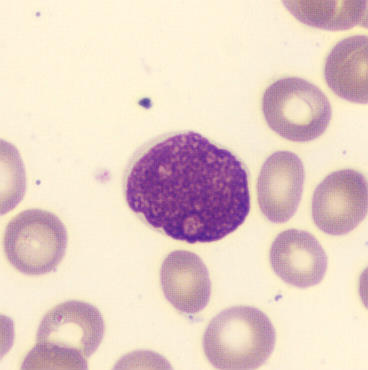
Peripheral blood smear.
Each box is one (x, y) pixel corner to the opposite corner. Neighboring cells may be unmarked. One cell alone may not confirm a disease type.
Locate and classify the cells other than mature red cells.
Lymphoblast: (123, 127) to (253, 247)